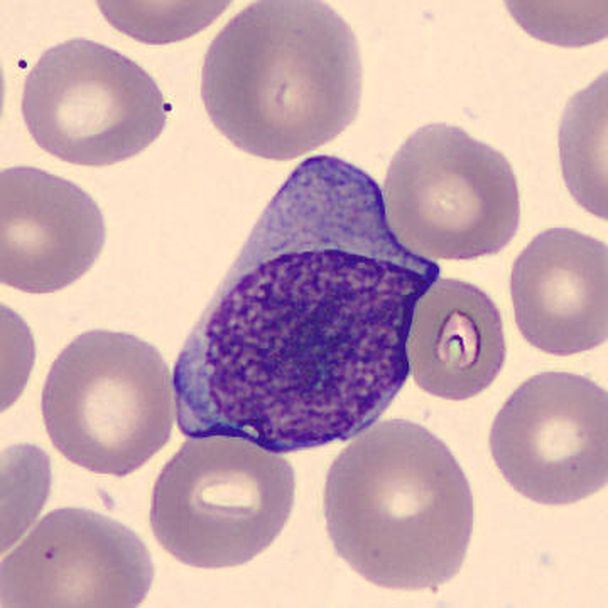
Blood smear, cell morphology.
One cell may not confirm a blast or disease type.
This is a myeloblast.